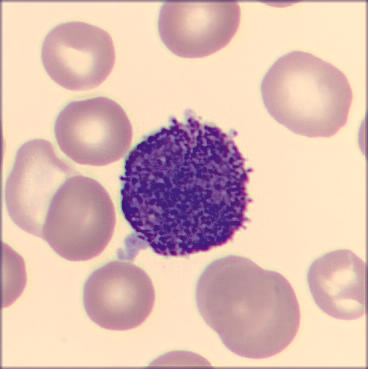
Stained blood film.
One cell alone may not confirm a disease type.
Basophil.